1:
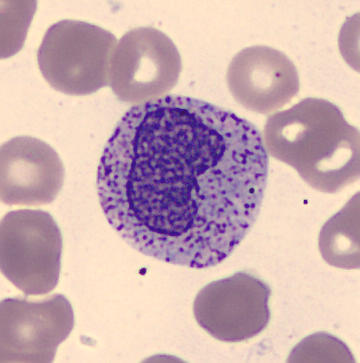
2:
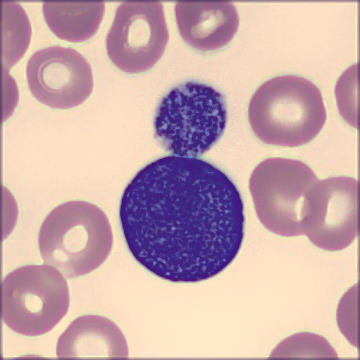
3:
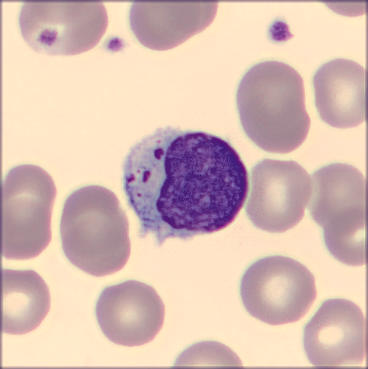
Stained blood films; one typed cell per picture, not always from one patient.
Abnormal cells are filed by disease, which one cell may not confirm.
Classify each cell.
1: metamyelocyte
2: undifferentiated blast
3: large granular lymphocyte